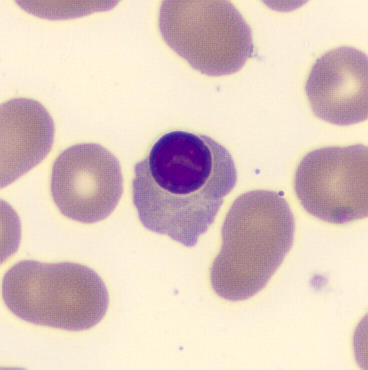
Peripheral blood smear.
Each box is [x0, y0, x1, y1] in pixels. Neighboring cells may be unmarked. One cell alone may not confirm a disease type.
Erythroblast: [130, 126, 236, 248]